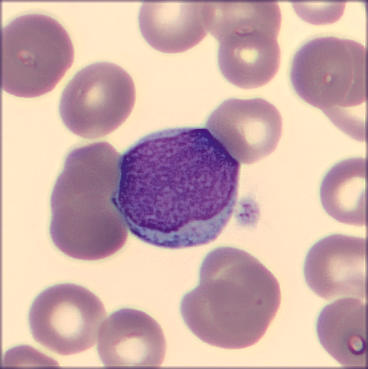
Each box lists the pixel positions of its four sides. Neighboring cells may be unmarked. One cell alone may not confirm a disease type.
Blood smear, cell morphology.
left=111, top=123, right=241, bottom=251: undifferentiated blast